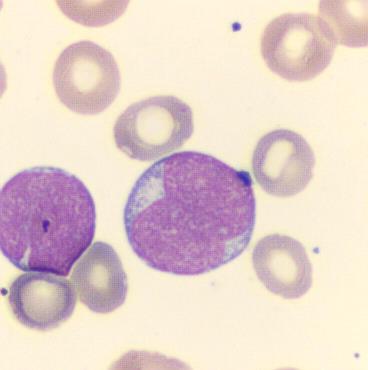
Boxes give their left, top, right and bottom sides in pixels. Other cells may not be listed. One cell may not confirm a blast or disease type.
Stained blood film.
Lymphoblast: left=1, top=164, right=98, bottom=277
Lymphoblast: left=124, top=161, right=260, bottom=267